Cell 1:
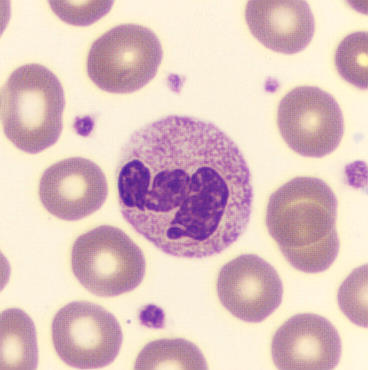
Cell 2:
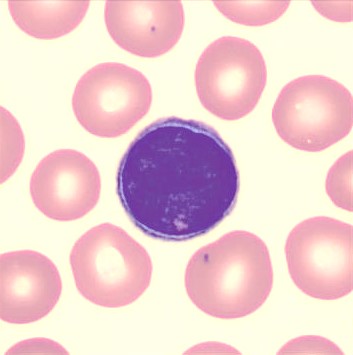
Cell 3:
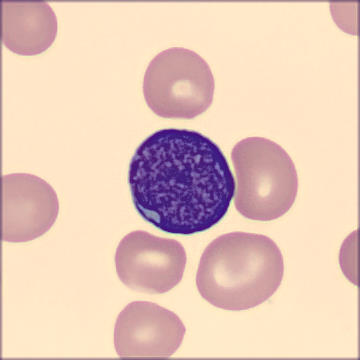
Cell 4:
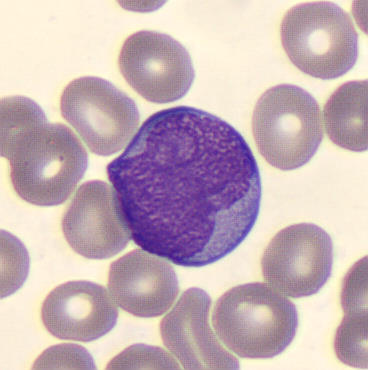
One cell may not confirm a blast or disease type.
Stained blood films; one typed cell per picture, not always from one patient.
Cell 1: neutrophil
Cell 2: Sézary cell
Cell 3: undifferentiated blast
Cell 4: myeloblast